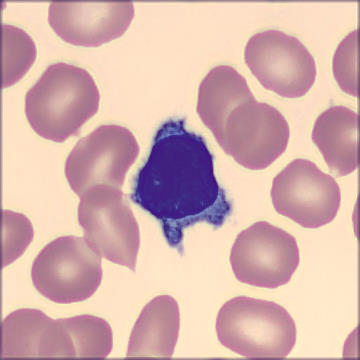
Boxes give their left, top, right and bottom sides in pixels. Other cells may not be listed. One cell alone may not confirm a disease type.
Stained blood film.
Chronic lymphocytic leukemia cell: left=130, top=116, right=230, bottom=248